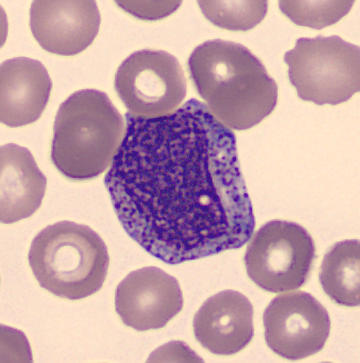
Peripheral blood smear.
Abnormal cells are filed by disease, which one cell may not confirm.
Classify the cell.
Promyelocyte.